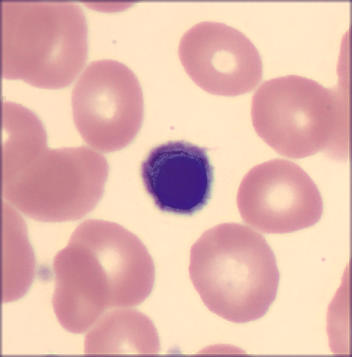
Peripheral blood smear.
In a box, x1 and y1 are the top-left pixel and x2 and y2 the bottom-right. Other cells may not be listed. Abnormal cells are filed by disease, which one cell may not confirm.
x1=141 y1=138 x2=214 y2=214: erythroblast